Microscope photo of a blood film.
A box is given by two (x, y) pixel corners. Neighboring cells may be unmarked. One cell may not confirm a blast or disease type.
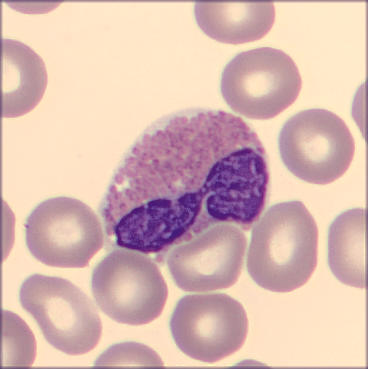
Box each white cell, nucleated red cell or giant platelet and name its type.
Eosinophil: (100, 104)-(268, 261)